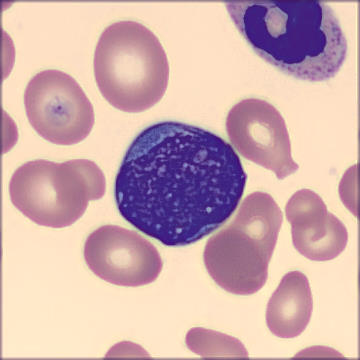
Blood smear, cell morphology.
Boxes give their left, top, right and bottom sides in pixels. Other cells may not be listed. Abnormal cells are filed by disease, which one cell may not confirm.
left=110, top=118, right=246, bottom=247: undifferentiated blast
left=231, top=0, right=335, bottom=80: neutrophil